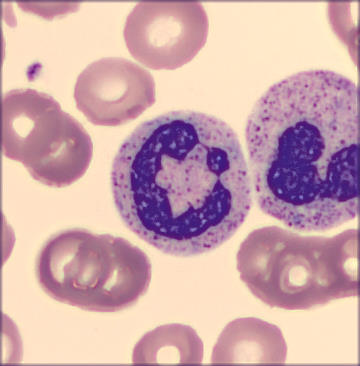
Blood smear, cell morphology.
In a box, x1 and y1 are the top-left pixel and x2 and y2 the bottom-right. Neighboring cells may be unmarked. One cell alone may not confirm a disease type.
Neutrophil: x1=110 y1=107 x2=251 y2=255
Neutrophil: x1=243 y1=68 x2=358 y2=232